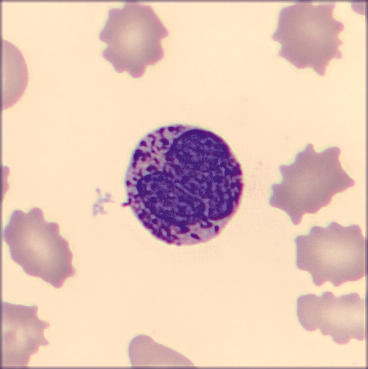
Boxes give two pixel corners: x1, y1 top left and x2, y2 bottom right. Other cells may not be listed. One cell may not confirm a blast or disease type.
Stained blood film.
Basophil: x1=122 y1=122 x2=245 y2=249